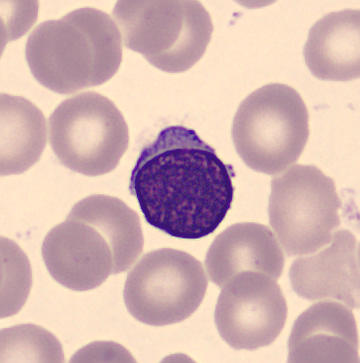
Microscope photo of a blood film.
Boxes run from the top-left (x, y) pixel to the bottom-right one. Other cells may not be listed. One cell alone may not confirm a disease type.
(129, 123) to (234, 239): Sézary cell